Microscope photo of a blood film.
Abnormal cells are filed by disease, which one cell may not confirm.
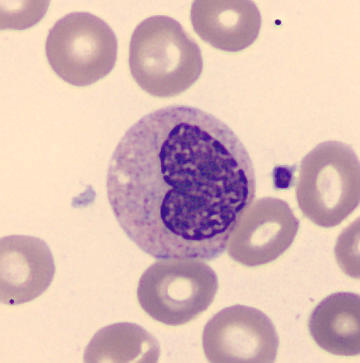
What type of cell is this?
This is a metamyelocyte.